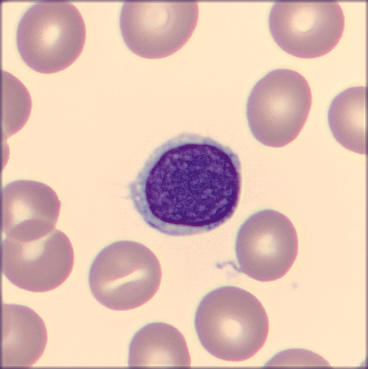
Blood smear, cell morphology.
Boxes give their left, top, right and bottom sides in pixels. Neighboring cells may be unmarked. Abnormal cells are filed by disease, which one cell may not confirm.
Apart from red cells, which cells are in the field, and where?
Lymphocyte: left=129, top=132, right=242, bottom=238